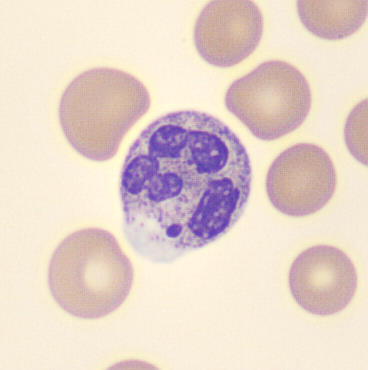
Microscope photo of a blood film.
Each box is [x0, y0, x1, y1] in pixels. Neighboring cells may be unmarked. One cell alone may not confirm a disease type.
Neutrophil: [116, 104, 256, 266]